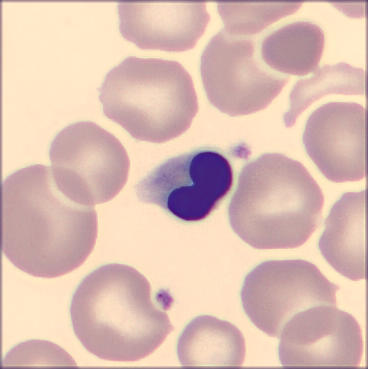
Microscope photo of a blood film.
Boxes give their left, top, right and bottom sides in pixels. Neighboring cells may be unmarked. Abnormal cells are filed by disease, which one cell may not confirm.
left=136, top=148, right=236, bottom=220: erythroblast